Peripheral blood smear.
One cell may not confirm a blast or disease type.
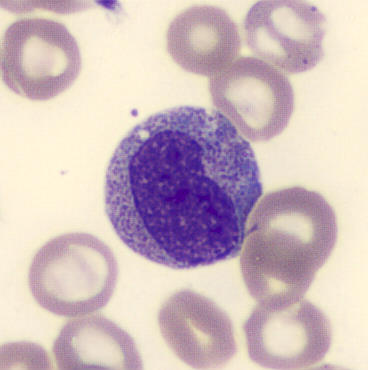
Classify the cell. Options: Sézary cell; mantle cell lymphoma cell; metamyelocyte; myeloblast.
Metamyelocyte.